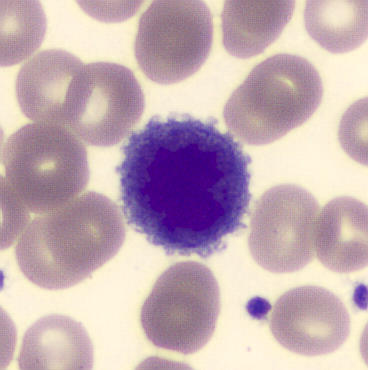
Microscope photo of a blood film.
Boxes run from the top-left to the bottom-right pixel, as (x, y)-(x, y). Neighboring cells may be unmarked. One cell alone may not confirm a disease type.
(116, 109)-(254, 259): giant platelet